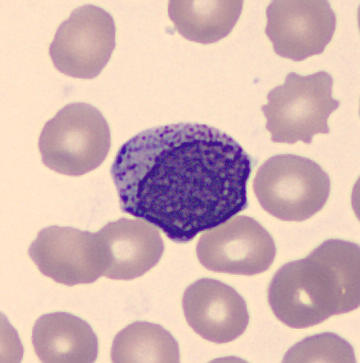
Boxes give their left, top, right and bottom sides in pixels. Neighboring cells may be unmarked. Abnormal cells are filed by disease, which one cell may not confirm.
Blood smear, cell morphology.
Myelocyte: left=110, top=118, right=251, bottom=243